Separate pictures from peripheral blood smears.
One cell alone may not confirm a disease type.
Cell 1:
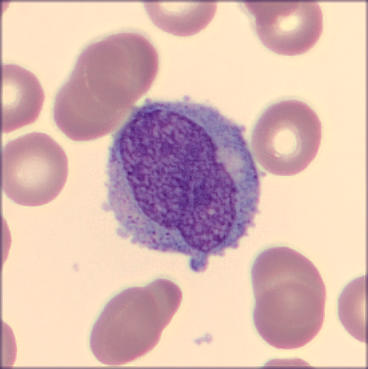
Monocyte.
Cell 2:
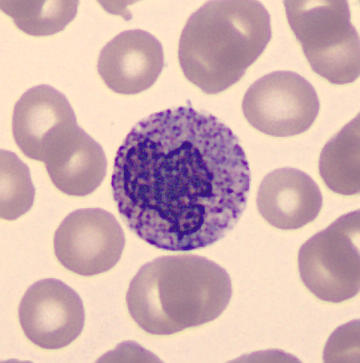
Metamyelocyte.